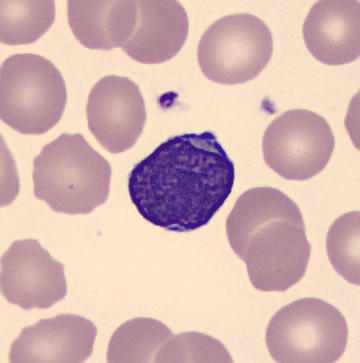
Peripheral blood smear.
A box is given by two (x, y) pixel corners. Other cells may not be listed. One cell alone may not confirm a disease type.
(126, 130)-(235, 234): Sézary cell